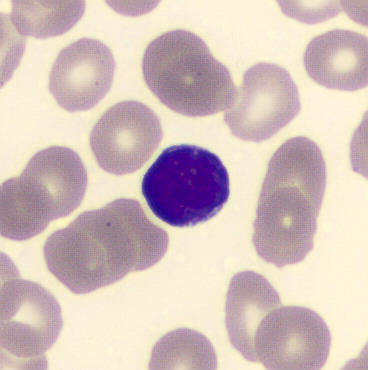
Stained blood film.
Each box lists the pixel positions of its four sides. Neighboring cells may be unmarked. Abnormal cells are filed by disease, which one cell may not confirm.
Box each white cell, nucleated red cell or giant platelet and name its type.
Chronic lymphocytic leukemia cell: left=139, top=141, right=233, bottom=228